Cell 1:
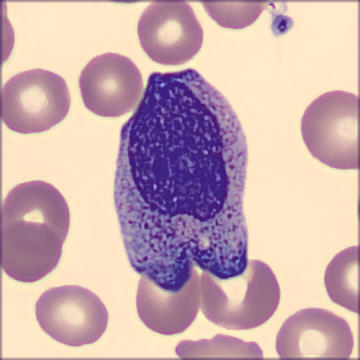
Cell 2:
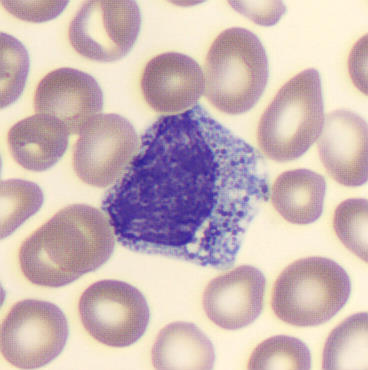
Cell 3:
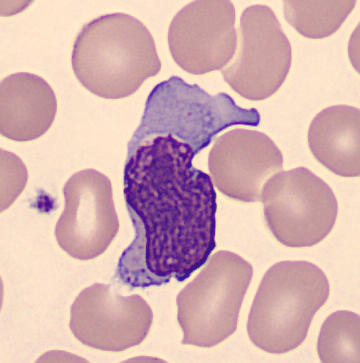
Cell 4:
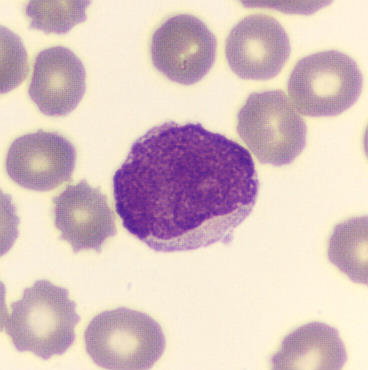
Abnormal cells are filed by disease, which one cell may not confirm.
Stained blood films; one typed cell per picture, not always from one patient.
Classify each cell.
Cell 1: acute promyelocytic leukemia (AML-M3) cell
Cell 2: myelocyte
Cell 3: hyperbasophilic/activated lymphocyte
Cell 4: acute promyelocytic leukemia (AML-M3) cell